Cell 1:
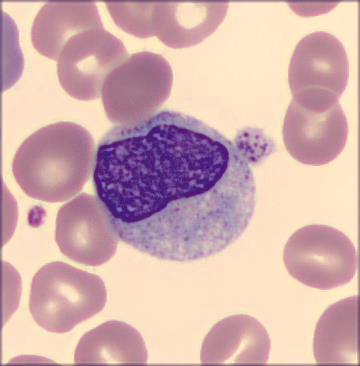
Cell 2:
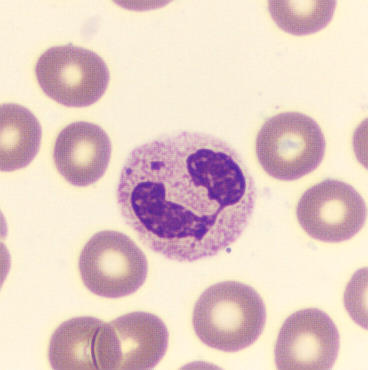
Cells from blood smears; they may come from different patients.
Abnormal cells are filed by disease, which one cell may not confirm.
Cell 1: monocyte
Cell 2: neutrophil